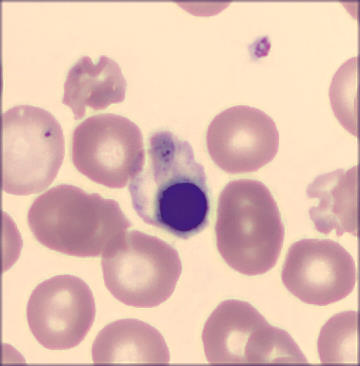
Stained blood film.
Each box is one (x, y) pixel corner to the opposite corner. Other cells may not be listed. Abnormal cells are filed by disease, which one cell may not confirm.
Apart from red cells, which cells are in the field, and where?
Erythroblast: (129, 130) to (210, 235)